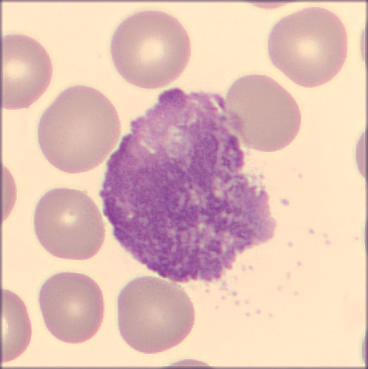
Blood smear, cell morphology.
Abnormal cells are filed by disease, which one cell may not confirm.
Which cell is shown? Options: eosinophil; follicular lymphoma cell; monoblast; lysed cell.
Lysed cell.